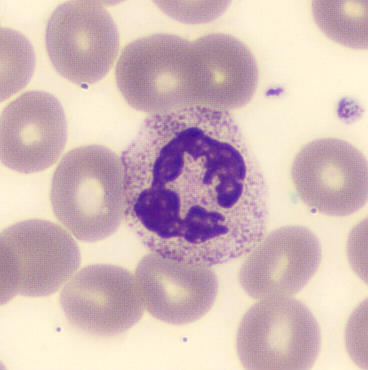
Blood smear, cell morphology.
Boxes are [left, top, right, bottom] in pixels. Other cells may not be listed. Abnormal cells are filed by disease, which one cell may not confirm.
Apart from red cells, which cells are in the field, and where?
Neutrophil: [118, 103, 270, 267]